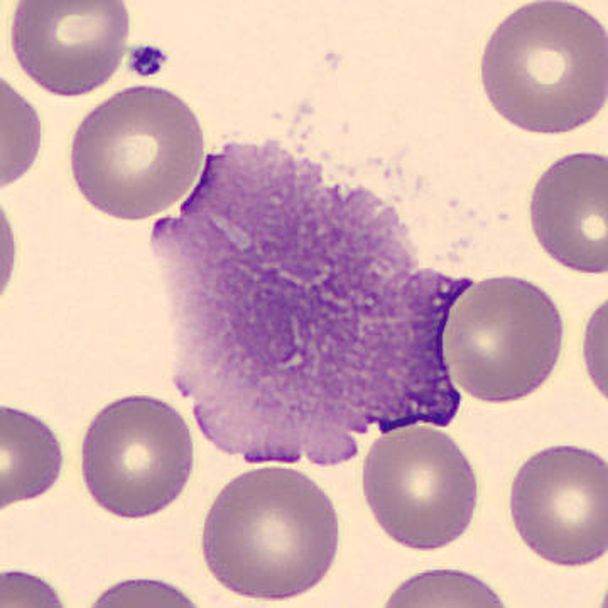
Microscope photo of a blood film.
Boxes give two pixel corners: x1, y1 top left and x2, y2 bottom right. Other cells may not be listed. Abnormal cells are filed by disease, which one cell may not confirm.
x1=158 y1=146 x2=458 y2=468: lysed cell